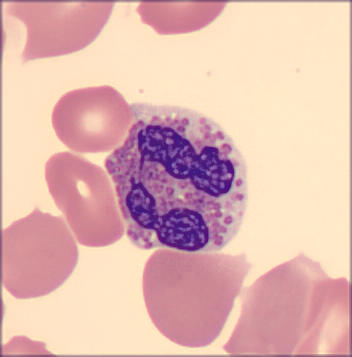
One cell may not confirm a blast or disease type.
Stained blood film.
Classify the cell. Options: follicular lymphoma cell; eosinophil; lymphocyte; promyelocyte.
Eosinophil.